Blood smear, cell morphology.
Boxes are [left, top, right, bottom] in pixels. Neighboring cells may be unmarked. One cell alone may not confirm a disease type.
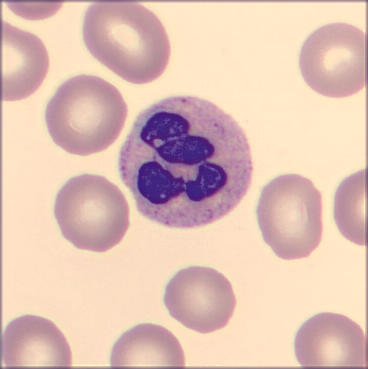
[118, 93, 254, 230]: neutrophil